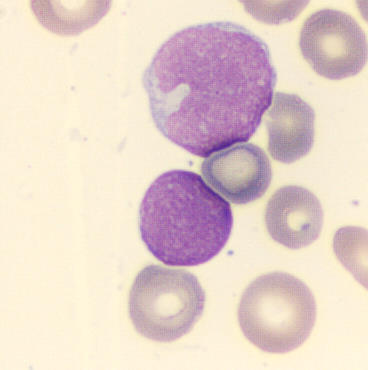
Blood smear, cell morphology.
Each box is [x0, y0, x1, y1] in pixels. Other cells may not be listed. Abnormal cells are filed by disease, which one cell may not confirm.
[112, 151, 249, 291]: lymphoblast
[143, 22, 303, 145]: lymphoblast